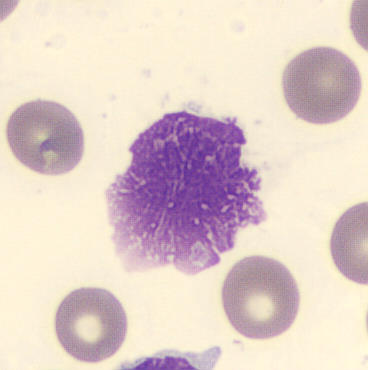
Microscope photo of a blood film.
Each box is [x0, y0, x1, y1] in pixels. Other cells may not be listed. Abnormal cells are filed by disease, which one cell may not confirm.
[104, 106, 265, 276]: lysed cell